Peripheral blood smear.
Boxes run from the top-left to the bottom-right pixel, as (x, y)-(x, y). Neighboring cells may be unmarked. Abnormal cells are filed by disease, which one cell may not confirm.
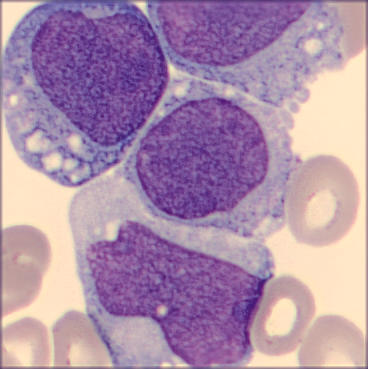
3 cells are marked: monoblast (3).
Monoblast: (1, 5)-(132, 179)
Monoblast: (54, 198)-(269, 369)
Monoblast: (123, 93)-(297, 241)